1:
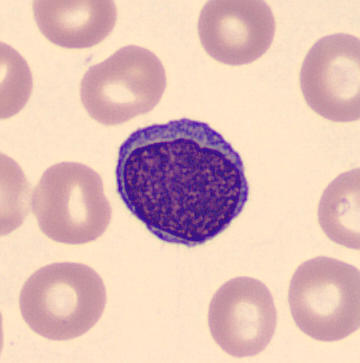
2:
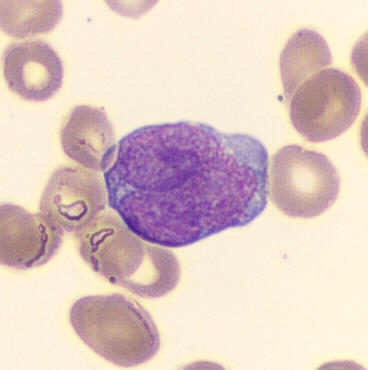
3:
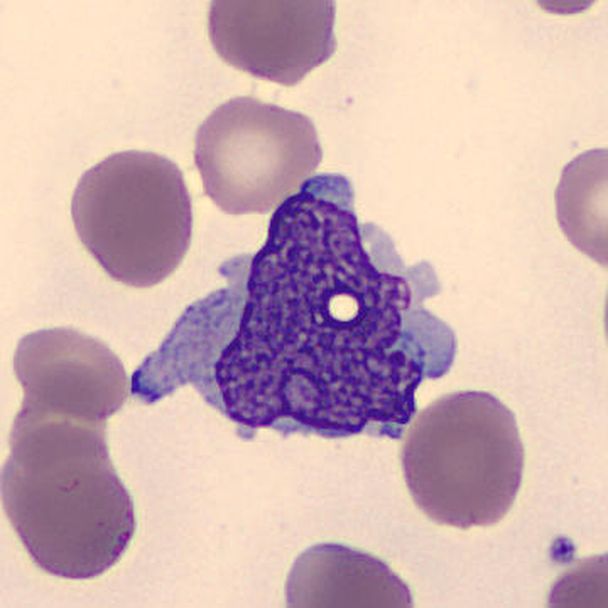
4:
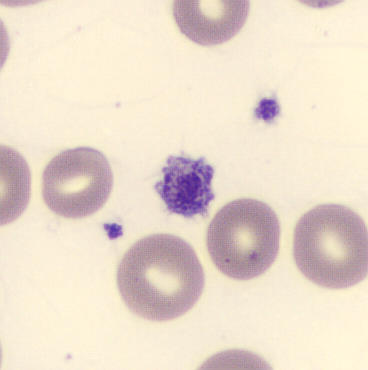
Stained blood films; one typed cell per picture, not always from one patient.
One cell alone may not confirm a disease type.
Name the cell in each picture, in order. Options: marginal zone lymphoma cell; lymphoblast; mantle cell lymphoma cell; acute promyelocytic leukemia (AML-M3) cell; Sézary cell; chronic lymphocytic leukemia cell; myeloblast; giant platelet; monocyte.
1: marginal zone lymphoma cell
2: acute promyelocytic leukemia (AML-M3) cell
3: myeloblast
4: giant platelet